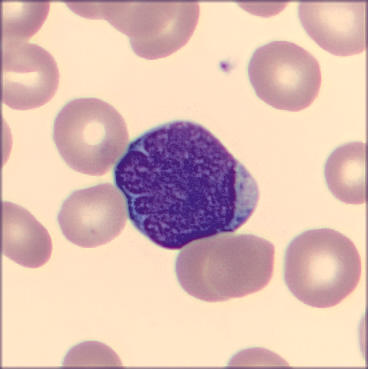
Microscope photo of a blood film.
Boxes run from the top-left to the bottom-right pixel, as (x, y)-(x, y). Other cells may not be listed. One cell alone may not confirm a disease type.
Lymphoblast: (113, 118)-(258, 251)